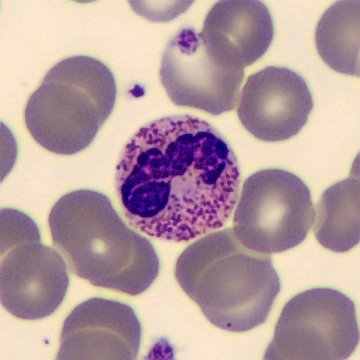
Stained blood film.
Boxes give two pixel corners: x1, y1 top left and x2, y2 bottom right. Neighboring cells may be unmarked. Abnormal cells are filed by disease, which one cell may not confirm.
Neutrophil: x1=114 y1=112 x2=242 y2=244